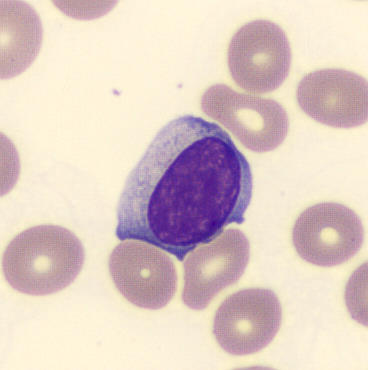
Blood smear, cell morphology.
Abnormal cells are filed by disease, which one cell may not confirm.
Classified as a hyperbasophilic/activated lymphocyte.